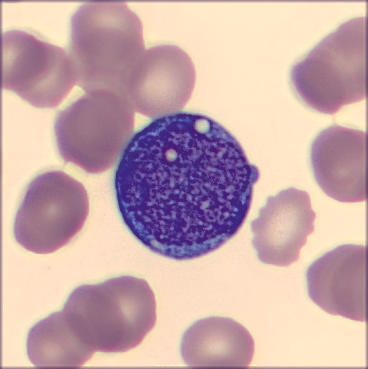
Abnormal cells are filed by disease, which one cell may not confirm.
Microscope photo of a blood film.
The cell is a lymphoblast.